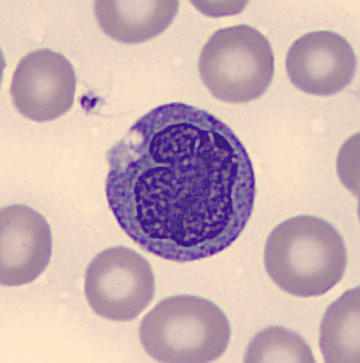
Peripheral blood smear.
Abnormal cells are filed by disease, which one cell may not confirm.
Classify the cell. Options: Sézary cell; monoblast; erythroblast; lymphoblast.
Monoblast.